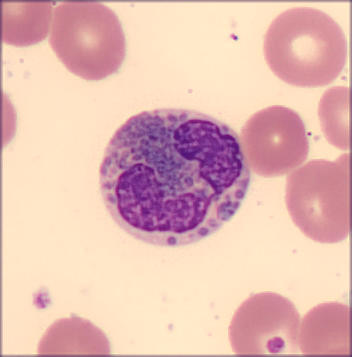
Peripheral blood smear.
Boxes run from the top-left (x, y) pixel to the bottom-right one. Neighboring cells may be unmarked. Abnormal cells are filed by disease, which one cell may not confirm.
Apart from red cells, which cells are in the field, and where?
Eosinophil: (97, 103) to (251, 249)